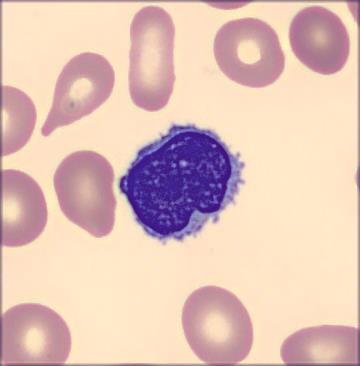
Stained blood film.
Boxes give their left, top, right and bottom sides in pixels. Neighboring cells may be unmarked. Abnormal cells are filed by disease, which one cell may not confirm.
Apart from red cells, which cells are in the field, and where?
Lymphocyte: left=117, top=122, right=244, bottom=243